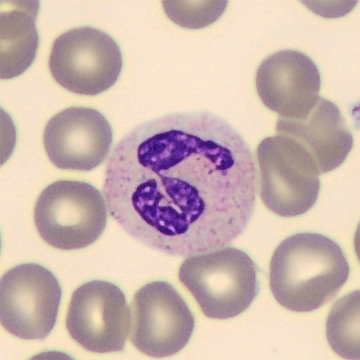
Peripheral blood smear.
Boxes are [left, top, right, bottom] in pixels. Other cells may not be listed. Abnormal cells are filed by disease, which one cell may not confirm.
Neutrophil: [100, 109, 259, 258]